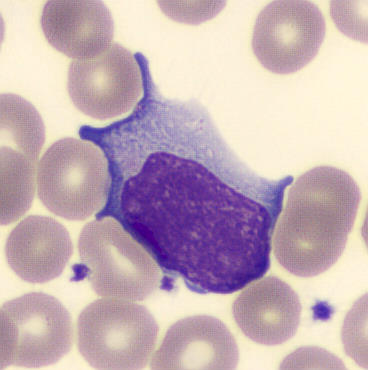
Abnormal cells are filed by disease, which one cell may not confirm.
Peripheral blood smear.
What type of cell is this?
This is a hyperbasophilic/activated lymphocyte.